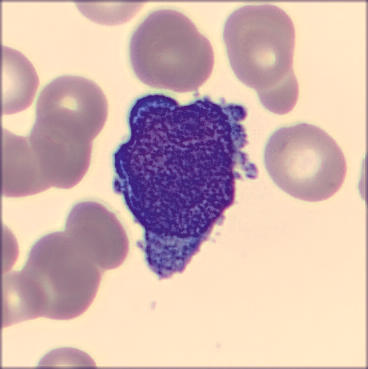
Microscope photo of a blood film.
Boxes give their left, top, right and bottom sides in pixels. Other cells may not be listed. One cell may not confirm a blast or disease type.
Acute promyelocytic leukemia (AML-M3) cell: left=109, top=89, right=246, bottom=277